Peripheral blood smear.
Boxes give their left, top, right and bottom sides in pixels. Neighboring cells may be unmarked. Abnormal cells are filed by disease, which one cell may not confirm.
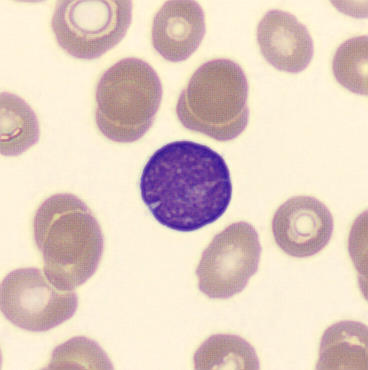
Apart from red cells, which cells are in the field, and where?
Lymphoblast: left=137, top=137, right=235, bottom=234